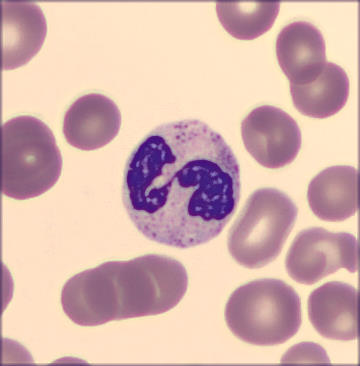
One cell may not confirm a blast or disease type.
Peripheral blood smear.
Classified as a neutrophil.